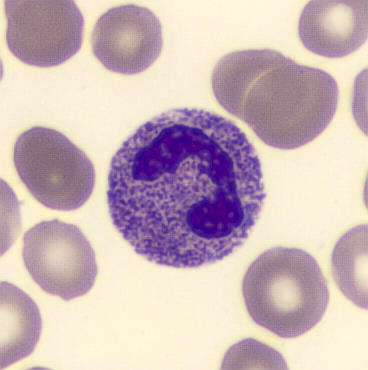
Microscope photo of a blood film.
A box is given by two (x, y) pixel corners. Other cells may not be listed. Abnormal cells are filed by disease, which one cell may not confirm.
Neutrophil: (103, 105)-(268, 271)